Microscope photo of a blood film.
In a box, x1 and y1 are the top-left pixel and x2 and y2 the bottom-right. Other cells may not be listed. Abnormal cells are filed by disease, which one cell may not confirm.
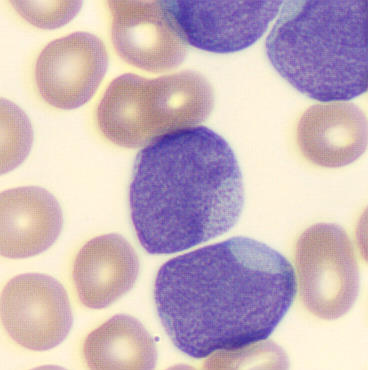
Myeloblast: x1=125 y1=121 x2=248 y2=258
Myeloblast: x1=151 y1=234 x2=299 y2=363
Lysed cell: x1=157 y1=0 x2=280 y2=68
Myeloblast: x1=280 y1=0 x2=365 y2=102
4 cells are marked: myeloblast (3) and lysed cell (1).